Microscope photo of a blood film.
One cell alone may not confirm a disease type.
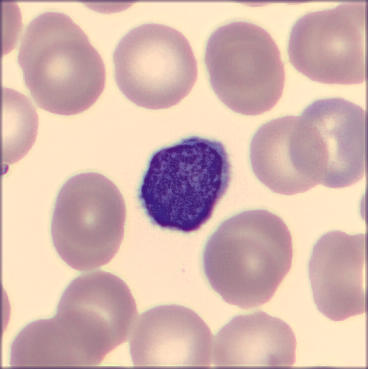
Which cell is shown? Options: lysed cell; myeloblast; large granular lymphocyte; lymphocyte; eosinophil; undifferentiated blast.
This is a lymphocyte.